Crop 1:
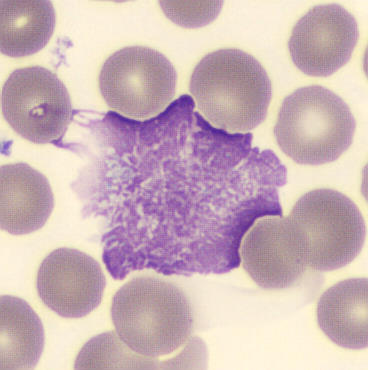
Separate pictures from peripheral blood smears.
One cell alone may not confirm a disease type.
Lysed cell.
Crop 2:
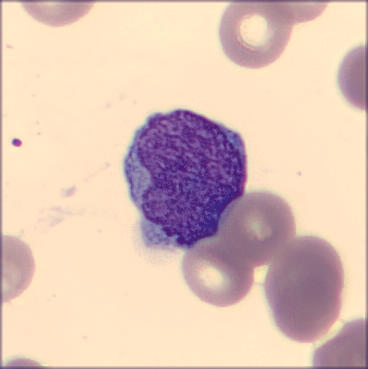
Undifferentiated blast.
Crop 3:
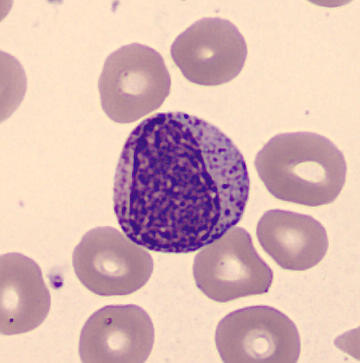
Myelocyte.